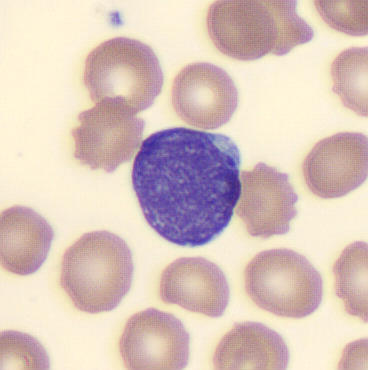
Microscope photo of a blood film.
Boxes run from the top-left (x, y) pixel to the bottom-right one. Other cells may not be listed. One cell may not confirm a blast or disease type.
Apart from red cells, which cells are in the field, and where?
Lymphoblast: (128, 123) to (246, 250)